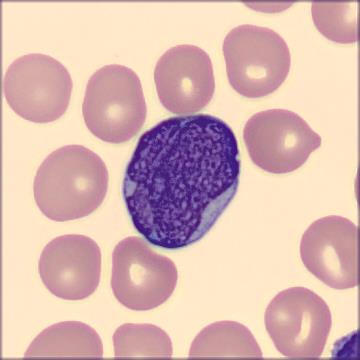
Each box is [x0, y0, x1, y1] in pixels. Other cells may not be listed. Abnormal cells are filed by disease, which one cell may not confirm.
Stained blood film.
Undifferentiated blast: [121, 113, 243, 251]